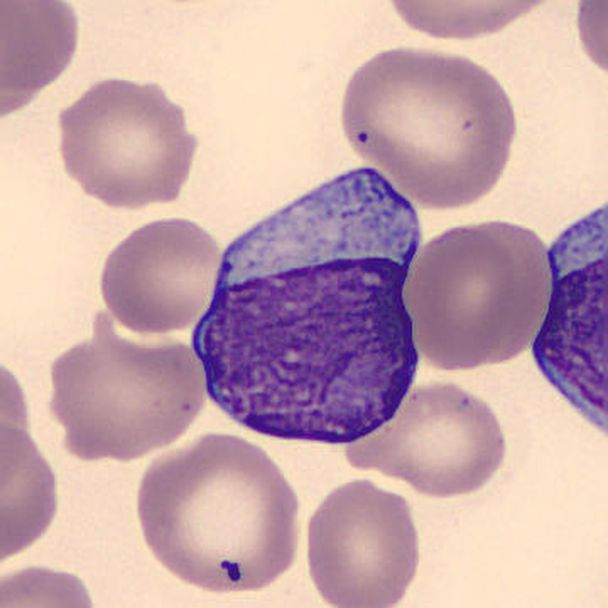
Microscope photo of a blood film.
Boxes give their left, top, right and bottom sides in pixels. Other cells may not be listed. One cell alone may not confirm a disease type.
Myeloblast: left=192, top=171, right=429, bottom=446